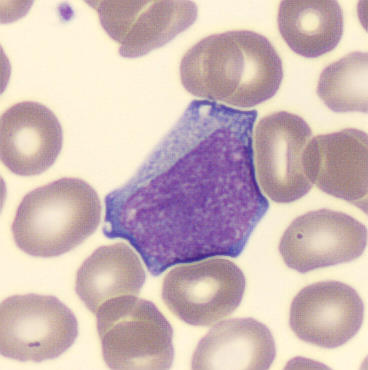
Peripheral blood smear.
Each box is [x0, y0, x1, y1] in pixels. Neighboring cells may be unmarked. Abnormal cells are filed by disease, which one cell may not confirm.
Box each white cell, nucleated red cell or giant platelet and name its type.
Undifferentiated blast: [99, 97, 274, 279]